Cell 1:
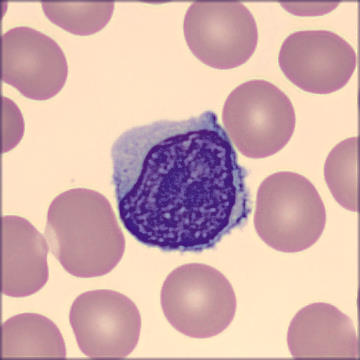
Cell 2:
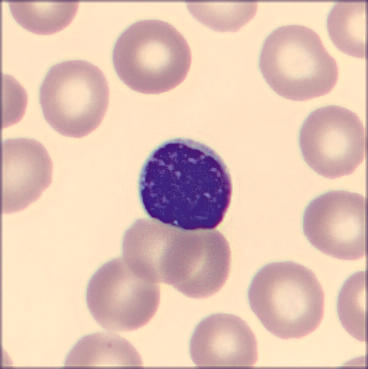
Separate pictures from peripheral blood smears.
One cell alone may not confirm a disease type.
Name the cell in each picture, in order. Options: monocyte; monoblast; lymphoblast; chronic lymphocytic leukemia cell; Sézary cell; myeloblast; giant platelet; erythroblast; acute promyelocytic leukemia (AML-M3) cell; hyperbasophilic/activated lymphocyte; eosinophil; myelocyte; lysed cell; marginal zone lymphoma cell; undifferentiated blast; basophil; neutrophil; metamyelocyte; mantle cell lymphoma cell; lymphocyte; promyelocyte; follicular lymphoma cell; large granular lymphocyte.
Cell 1: chronic lymphocytic leukemia cell
Cell 2: chronic lymphocytic leukemia cell